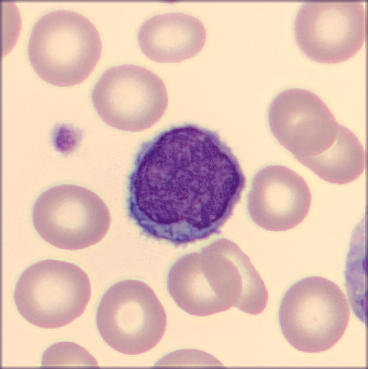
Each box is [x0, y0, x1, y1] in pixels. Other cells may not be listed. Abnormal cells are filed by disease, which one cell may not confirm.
Peripheral blood smear.
Marginal zone lymphoma cell: [125, 123, 245, 246]